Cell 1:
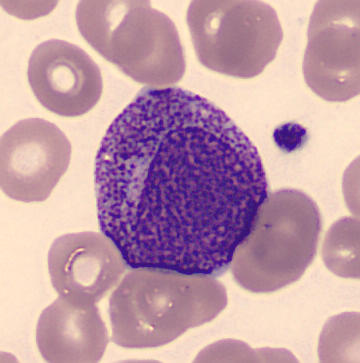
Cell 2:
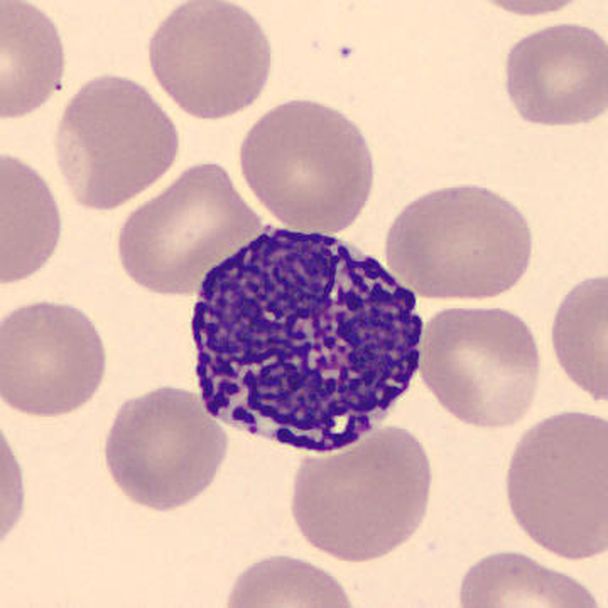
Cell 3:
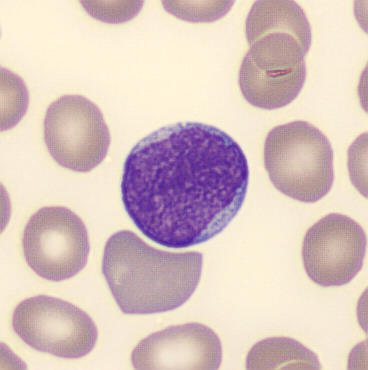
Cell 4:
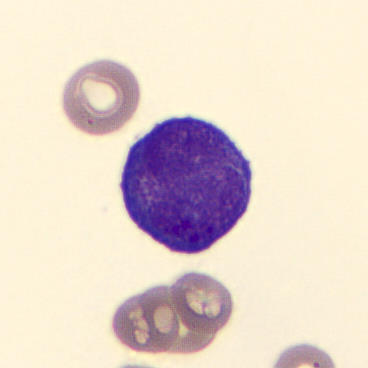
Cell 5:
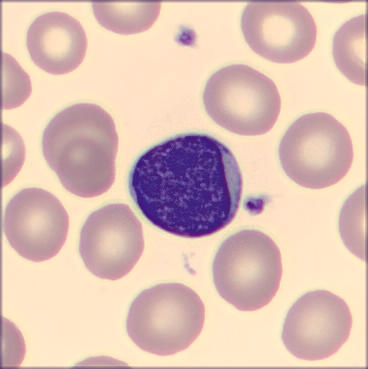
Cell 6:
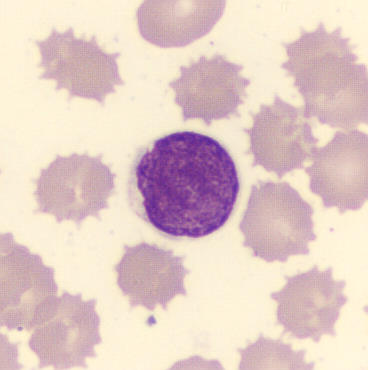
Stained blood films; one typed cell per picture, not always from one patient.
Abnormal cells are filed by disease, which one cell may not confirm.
Cell 1: promyelocyte
Cell 2: basophil
Cell 3: lymphoblast
Cell 4: acute promyelocytic leukemia (AML-M3) cell
Cell 5: chronic lymphocytic leukemia cell
Cell 6: undifferentiated blast